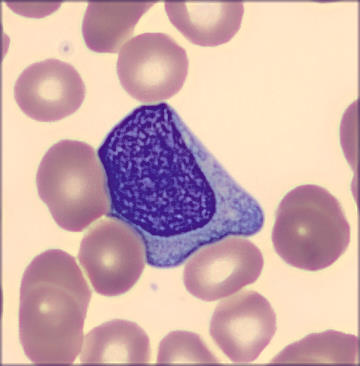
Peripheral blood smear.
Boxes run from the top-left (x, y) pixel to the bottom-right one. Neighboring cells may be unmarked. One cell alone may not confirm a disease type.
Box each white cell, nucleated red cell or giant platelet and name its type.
Undifferentiated blast: (95, 100) to (259, 268)